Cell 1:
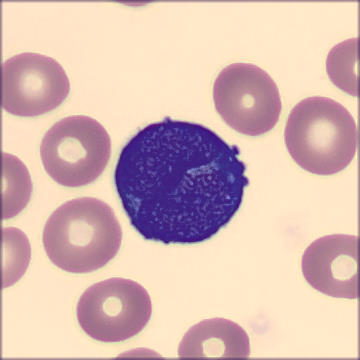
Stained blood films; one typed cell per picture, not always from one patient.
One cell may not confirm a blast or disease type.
Acute promyelocytic leukemia (AML-M3) cell.
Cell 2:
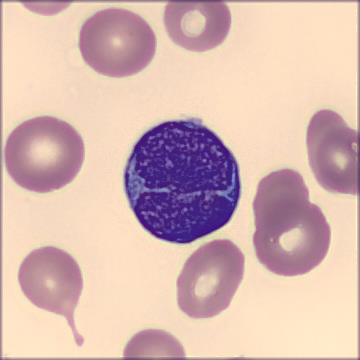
Undifferentiated blast.
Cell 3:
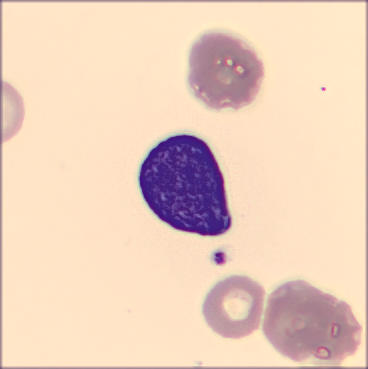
Lymphoblast.
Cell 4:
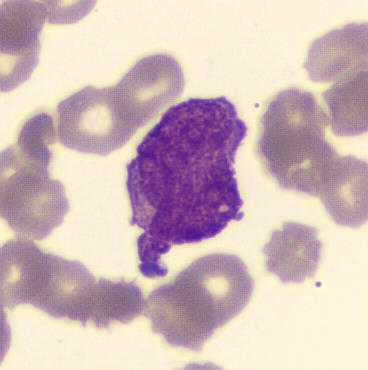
Acute promyelocytic leukemia (AML-M3) cell.
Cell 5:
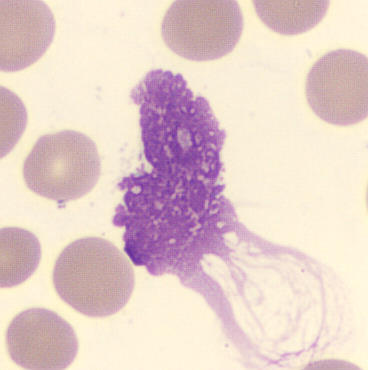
Lysed cell.
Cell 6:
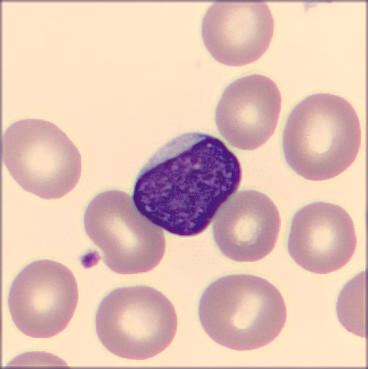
Lymphocyte.
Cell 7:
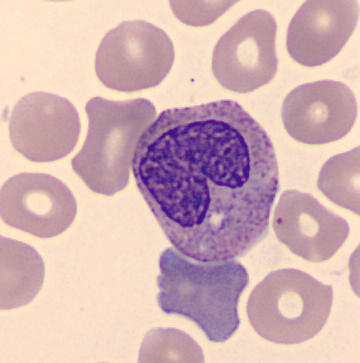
Metamyelocyte.
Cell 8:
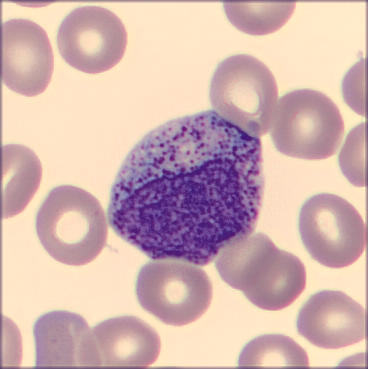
Myelocyte.